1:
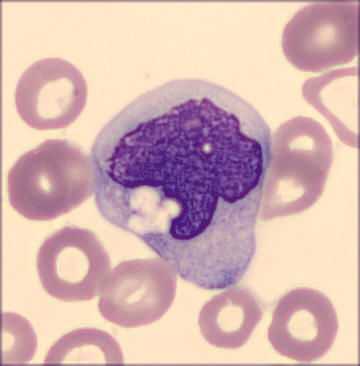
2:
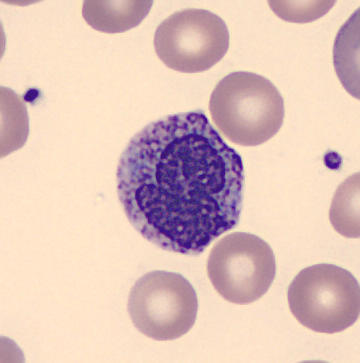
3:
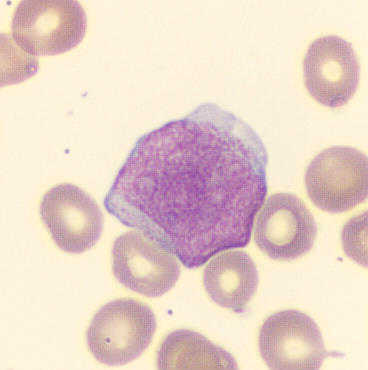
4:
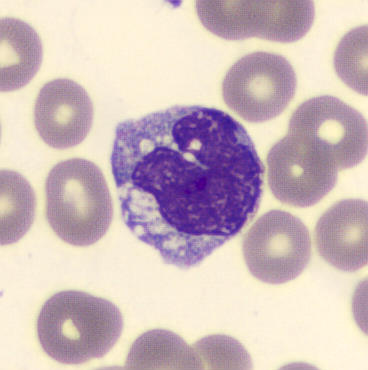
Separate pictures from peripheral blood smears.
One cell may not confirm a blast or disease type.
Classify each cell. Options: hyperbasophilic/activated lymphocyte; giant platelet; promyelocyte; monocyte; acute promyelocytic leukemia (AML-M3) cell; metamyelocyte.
1: monocyte
2: metamyelocyte
3: acute promyelocytic leukemia (AML-M3) cell
4: monocyte